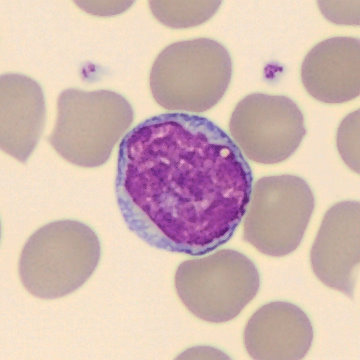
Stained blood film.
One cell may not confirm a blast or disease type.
The cell is a chronic lymphocytic leukemia cell.